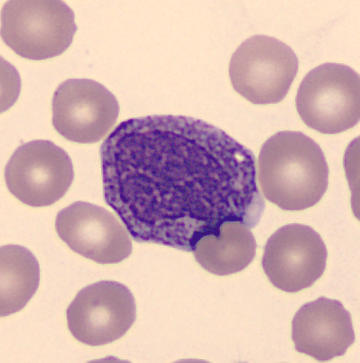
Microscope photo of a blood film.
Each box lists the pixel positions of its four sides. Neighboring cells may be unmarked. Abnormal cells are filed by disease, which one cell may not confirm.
Myelocyte: left=98, top=110, right=264, bottom=253